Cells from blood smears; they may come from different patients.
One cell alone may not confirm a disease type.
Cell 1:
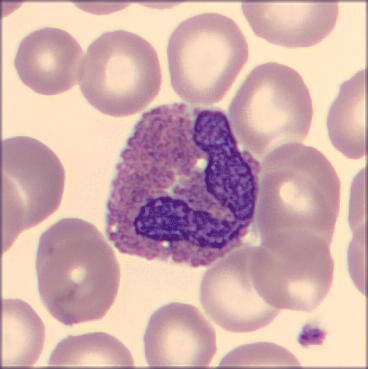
Eosinophil.
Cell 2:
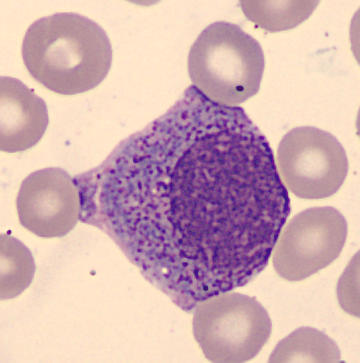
Promyelocyte.
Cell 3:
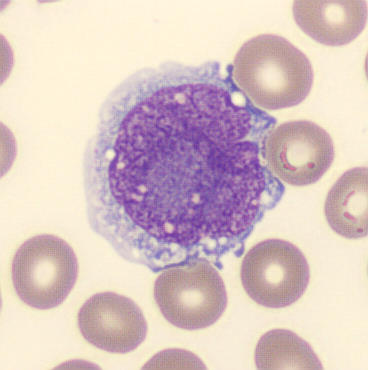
Monoblast.
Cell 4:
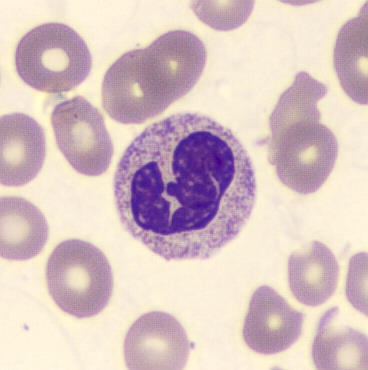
Neutrophil.